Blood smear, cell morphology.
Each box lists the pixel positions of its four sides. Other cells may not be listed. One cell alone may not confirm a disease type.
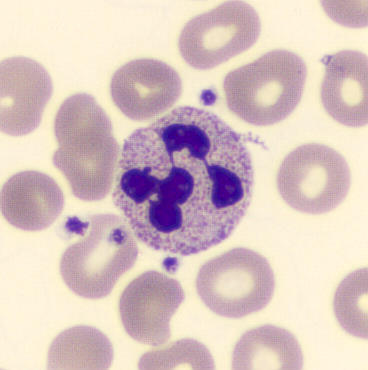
left=112, top=104, right=256, bottom=257: neutrophil